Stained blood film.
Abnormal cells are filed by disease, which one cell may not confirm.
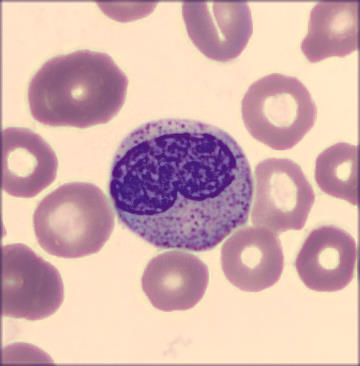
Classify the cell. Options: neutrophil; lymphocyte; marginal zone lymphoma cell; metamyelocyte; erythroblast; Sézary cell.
Metamyelocyte.